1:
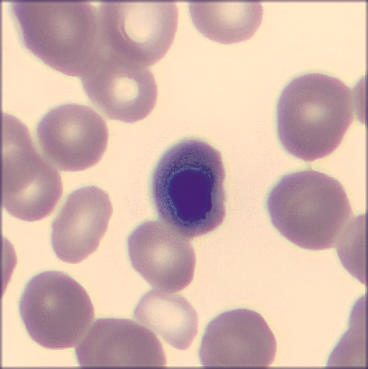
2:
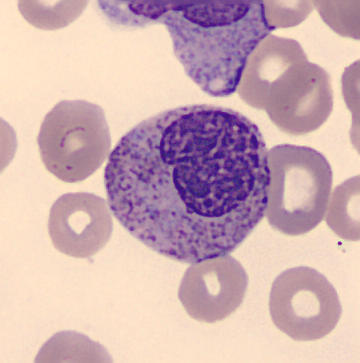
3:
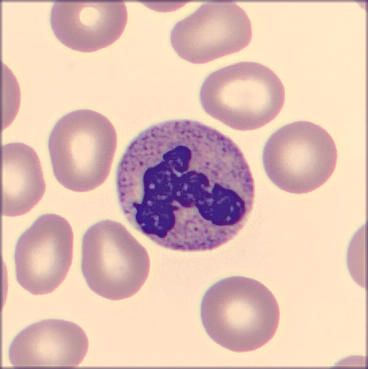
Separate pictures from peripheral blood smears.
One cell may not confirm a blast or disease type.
1: erythroblast
2: myelocyte
3: neutrophil